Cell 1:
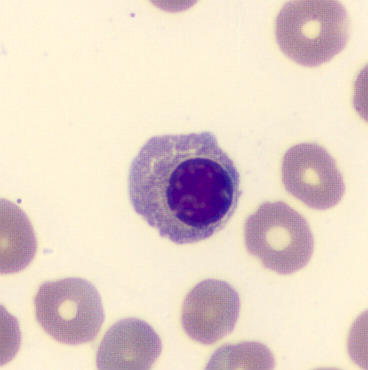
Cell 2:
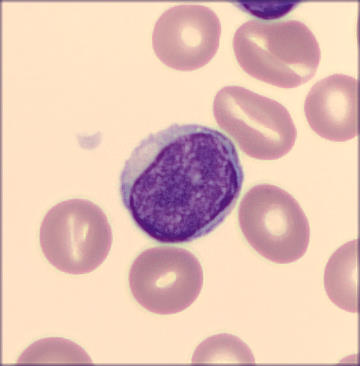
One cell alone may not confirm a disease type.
Stained blood films; one typed cell per picture, not always from one patient.
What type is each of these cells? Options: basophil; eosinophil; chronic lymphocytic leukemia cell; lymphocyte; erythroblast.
Cell 1: erythroblast
Cell 2: chronic lymphocytic leukemia cell